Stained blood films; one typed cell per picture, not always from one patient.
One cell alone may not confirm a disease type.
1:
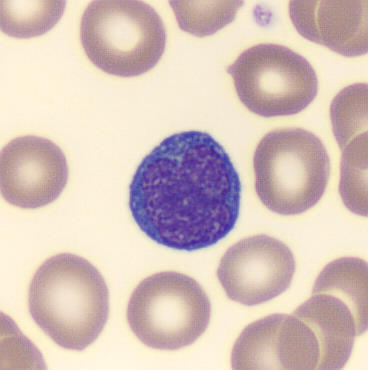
Hyperbasophilic/activated lymphocyte.
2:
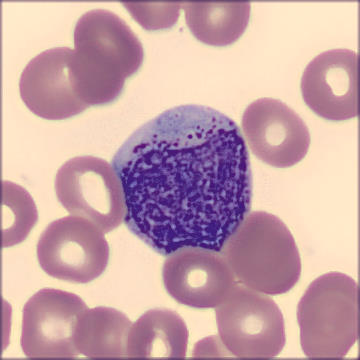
Acute promyelocytic leukemia (AML-M3) cell.